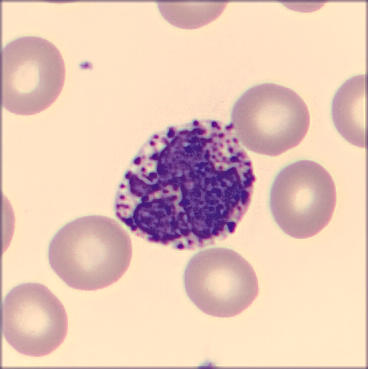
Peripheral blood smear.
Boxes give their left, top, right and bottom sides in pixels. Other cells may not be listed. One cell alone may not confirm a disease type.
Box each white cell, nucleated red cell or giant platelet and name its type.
Basophil: left=112, top=118, right=255, bottom=252